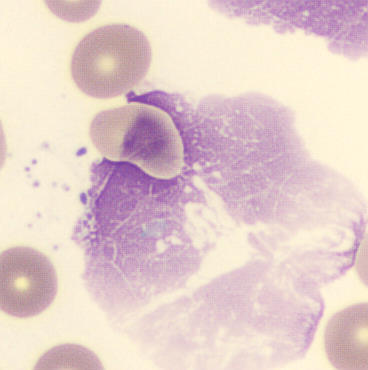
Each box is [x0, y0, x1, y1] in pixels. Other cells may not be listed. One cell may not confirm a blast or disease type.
Blood smear, cell morphology.
Lysed cell: [83, 95, 308, 359]